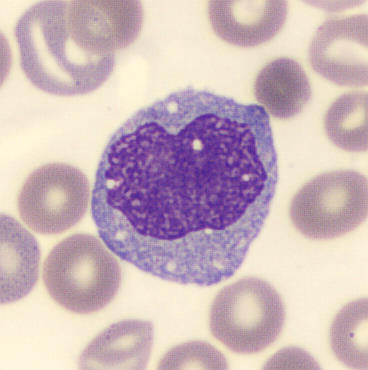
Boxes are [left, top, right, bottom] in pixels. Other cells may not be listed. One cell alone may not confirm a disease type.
Blood smear, cell morphology.
[89, 84, 279, 291]: monocyte